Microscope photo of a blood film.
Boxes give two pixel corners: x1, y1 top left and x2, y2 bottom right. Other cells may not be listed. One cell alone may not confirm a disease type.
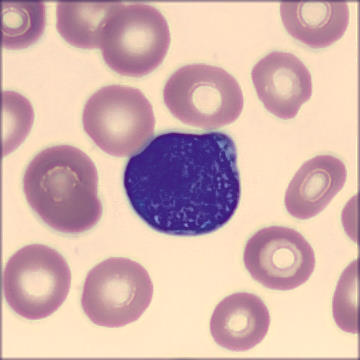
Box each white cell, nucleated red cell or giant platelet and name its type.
Undifferentiated blast: x1=123 y1=129 x2=243 y2=238